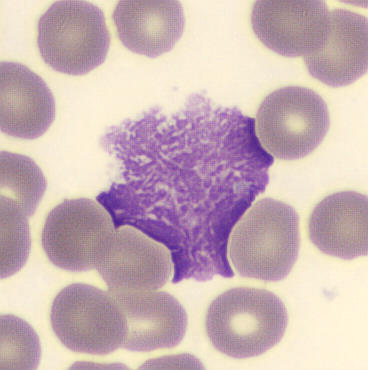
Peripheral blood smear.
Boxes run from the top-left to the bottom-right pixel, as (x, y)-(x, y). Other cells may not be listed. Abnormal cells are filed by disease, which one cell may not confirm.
(95, 93)-(273, 286): lysed cell